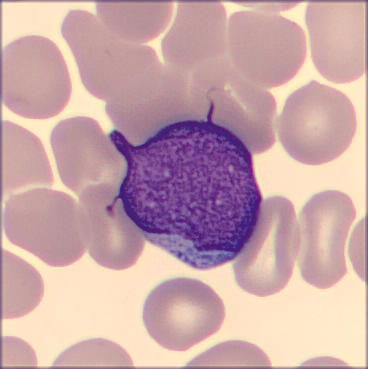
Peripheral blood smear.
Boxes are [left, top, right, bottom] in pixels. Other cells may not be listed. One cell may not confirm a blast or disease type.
Undifferentiated blast: [117, 117, 262, 270]